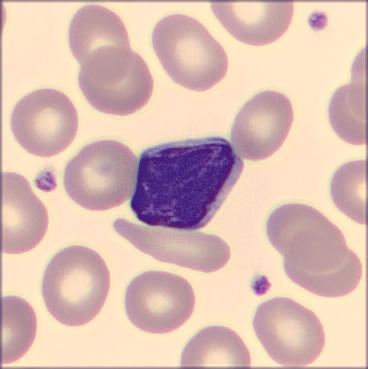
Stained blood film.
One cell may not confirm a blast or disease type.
Chronic lymphocytic leukemia cell.